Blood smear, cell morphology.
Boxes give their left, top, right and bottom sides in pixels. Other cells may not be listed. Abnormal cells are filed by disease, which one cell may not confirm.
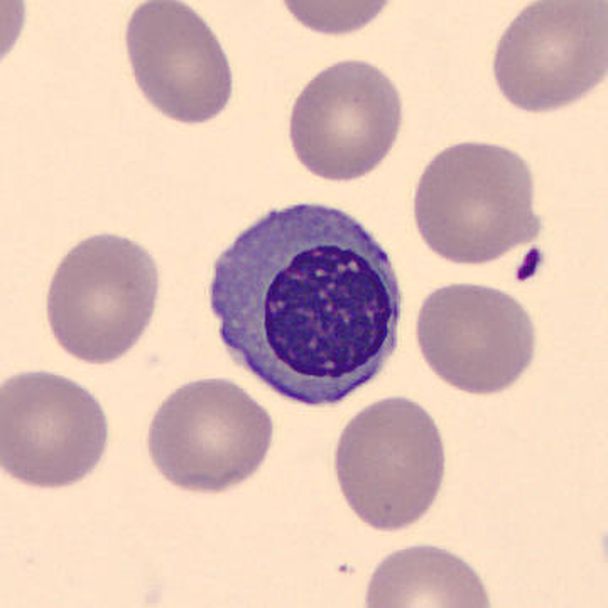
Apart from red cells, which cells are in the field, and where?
Erythroblast: left=210, top=202, right=403, bottom=407